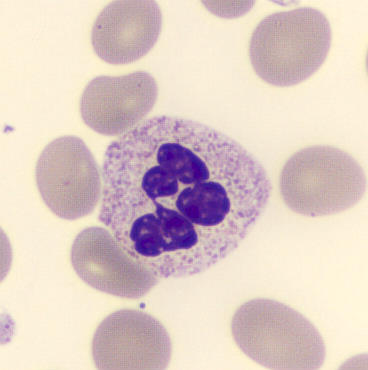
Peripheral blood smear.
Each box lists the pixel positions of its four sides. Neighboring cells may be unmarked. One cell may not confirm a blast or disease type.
Neutrophil: left=93, top=111, right=271, bottom=281